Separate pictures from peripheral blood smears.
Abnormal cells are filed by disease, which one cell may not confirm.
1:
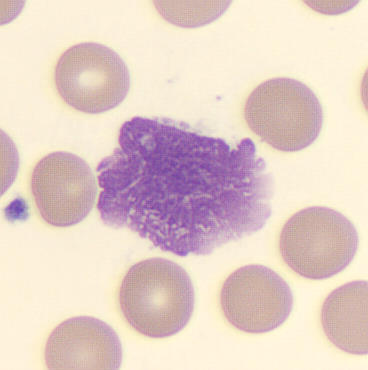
Lysed cell.
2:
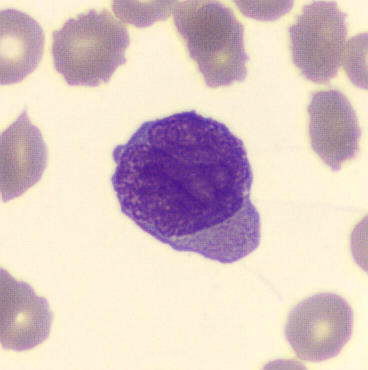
Acute promyelocytic leukemia (AML-M3) cell.
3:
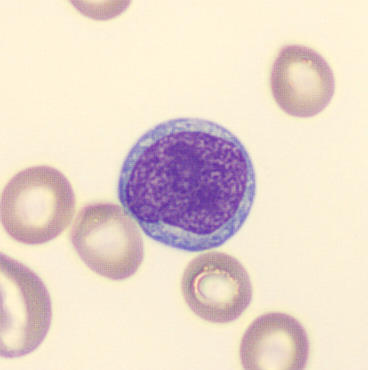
Hyperbasophilic/activated lymphocyte.
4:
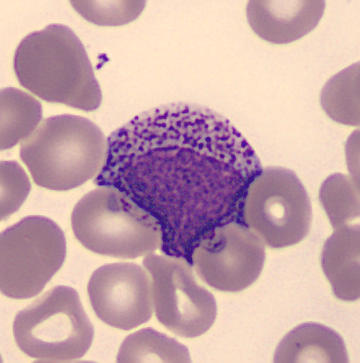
Promyelocyte.